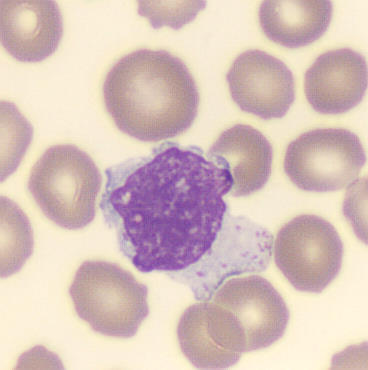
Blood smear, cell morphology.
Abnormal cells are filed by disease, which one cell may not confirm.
Large granular lymphocyte.